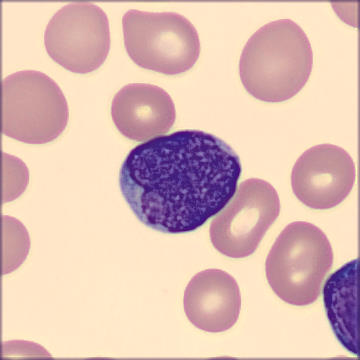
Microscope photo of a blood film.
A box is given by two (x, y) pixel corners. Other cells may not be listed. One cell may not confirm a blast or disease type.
(118, 129)-(242, 235): undifferentiated blast